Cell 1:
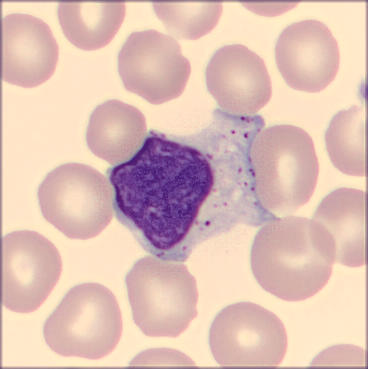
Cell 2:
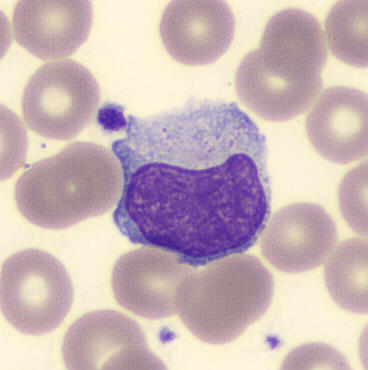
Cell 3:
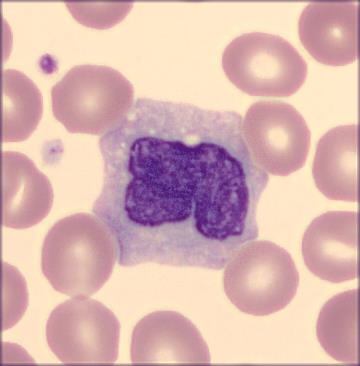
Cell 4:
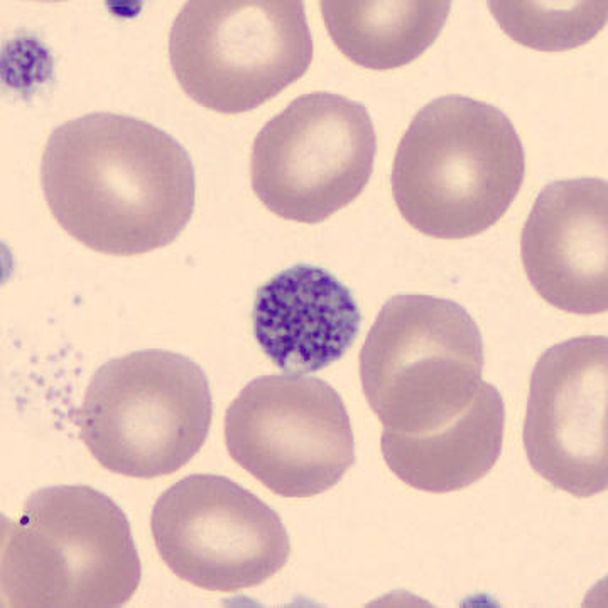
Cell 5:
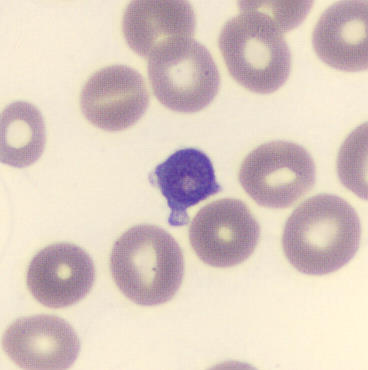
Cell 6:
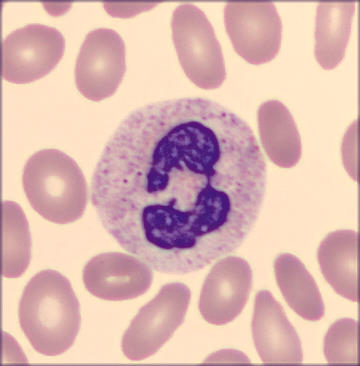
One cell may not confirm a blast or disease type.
Stained blood films; one typed cell per picture, not always from one patient.
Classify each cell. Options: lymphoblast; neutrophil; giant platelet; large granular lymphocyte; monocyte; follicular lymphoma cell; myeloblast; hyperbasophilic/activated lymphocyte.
Cell 1: large granular lymphocyte
Cell 2: hyperbasophilic/activated lymphocyte
Cell 3: monocyte
Cell 4: giant platelet
Cell 5: giant platelet
Cell 6: neutrophil